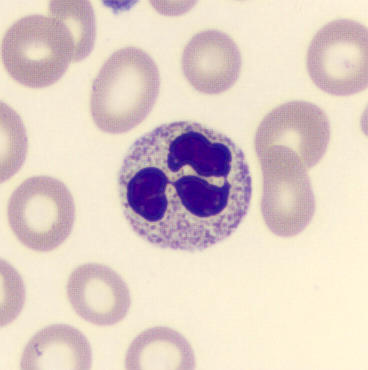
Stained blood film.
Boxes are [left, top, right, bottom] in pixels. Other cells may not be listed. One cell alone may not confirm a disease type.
[116, 117, 256, 254]: neutrophil